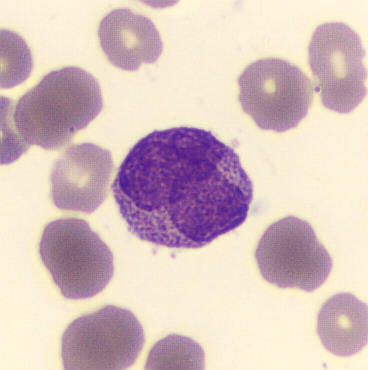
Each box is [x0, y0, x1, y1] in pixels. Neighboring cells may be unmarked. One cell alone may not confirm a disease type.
Microscope photo of a blood film.
Acute promyelocytic leukemia (AML-M3) cell: [110, 123, 254, 253]